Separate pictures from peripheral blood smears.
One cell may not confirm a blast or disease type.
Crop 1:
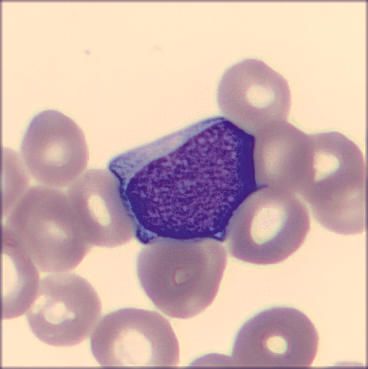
Undifferentiated blast.
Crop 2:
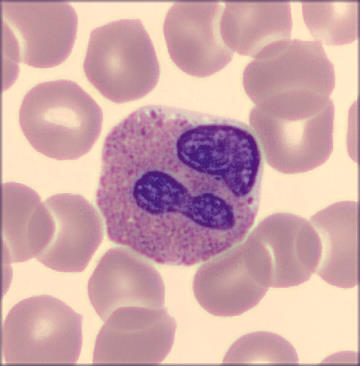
Eosinophil.